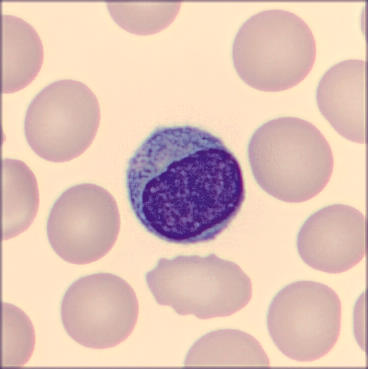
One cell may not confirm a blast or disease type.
Peripheral blood smear.
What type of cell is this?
Large granular lymphocyte.